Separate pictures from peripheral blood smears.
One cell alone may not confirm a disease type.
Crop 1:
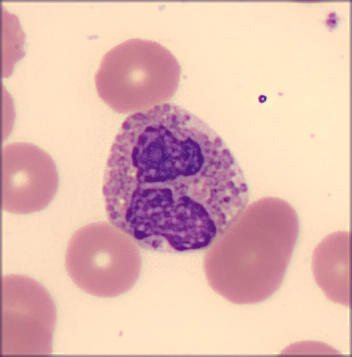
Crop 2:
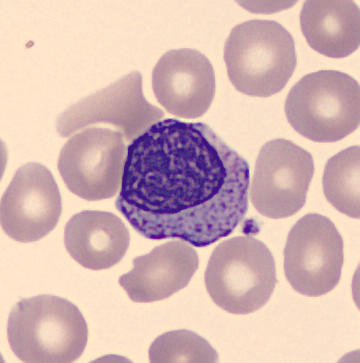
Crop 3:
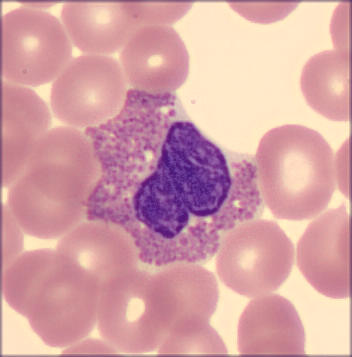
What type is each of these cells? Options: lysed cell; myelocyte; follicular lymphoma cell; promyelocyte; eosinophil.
Crop 1: eosinophil
Crop 2: myelocyte
Crop 3: eosinophil